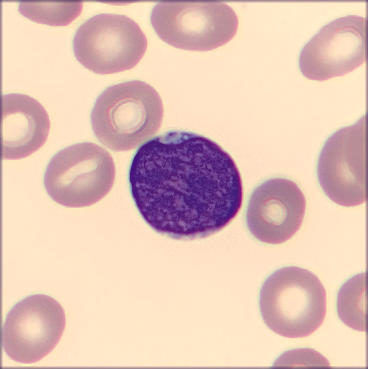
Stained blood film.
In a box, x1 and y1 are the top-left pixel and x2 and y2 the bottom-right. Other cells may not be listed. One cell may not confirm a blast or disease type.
Lymphoblast: x1=127 y1=128 x2=243 y2=240